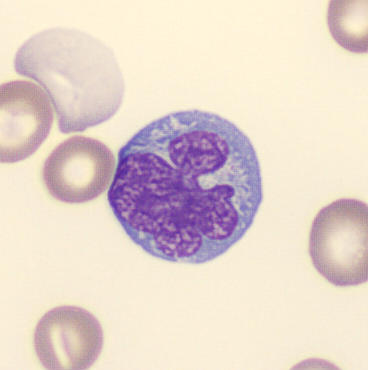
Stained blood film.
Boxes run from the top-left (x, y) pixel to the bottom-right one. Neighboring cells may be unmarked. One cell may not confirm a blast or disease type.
(105, 106) to (267, 268): hyperbasophilic/activated lymphocyte